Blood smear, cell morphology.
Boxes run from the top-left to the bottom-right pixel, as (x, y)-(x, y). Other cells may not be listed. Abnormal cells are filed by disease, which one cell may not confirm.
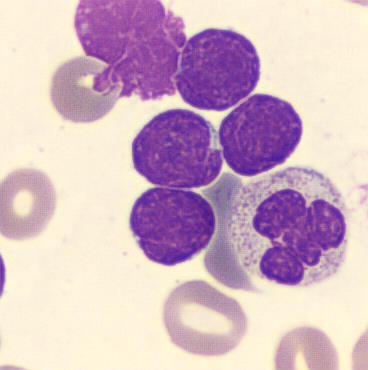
4 cells are marked: follicular lymphoma cell (3) and neutrophil (1).
Follicular lymphoma cell: (105, 173)-(244, 302)
Follicular lymphoma cell: (175, 25)-(263, 110)
Follicular lymphoma cell: (217, 92)-(305, 175)
Neutrophil: (239, 150)-(350, 295)